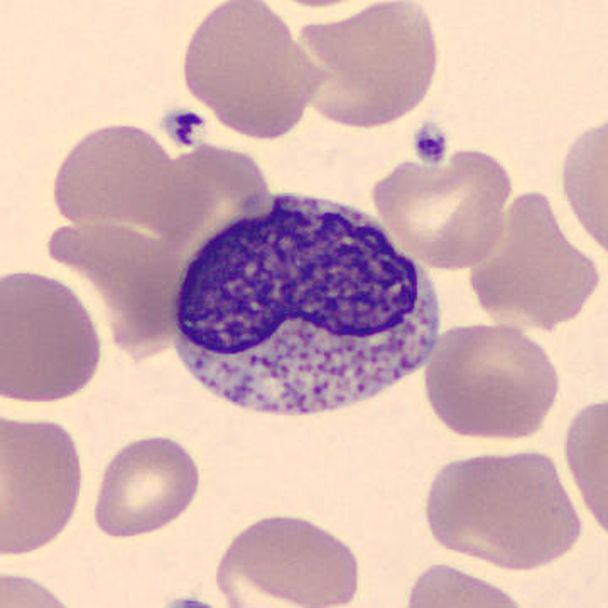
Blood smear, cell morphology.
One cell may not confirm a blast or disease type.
Metamyelocyte.